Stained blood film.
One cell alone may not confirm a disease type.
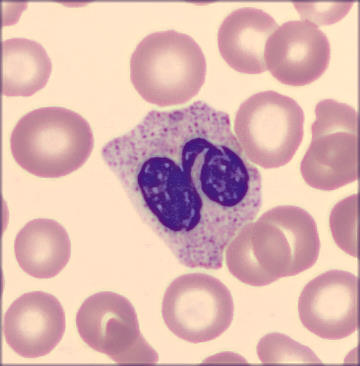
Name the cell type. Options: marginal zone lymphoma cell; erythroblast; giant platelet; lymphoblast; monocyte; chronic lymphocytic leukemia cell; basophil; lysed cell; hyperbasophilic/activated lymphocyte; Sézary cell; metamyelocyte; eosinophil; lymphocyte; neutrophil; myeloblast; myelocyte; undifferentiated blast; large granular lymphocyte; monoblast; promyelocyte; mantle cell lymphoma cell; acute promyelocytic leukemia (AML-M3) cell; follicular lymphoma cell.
Neutrophil.